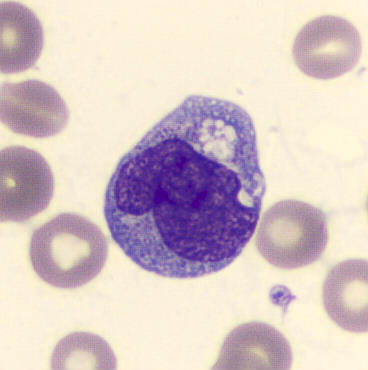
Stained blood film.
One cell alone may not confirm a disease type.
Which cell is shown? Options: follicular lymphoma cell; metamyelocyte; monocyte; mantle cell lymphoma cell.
This is a monocyte.